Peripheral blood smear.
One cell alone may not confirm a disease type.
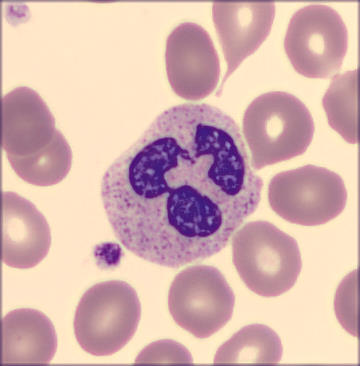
Neutrophil.